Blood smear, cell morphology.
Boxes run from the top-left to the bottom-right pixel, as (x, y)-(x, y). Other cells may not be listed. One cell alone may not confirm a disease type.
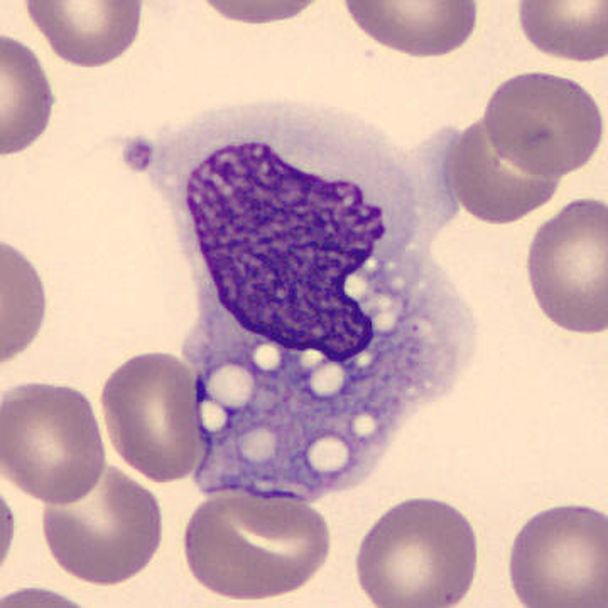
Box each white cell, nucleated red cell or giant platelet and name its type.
Monocyte: (165, 90)-(474, 520)